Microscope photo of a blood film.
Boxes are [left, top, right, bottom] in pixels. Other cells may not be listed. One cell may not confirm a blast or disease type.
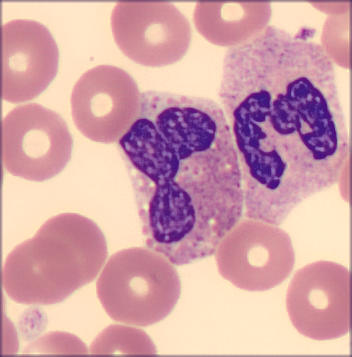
Eosinophil: [117, 88, 244, 267]
Eosinophil: [215, 24, 349, 226]